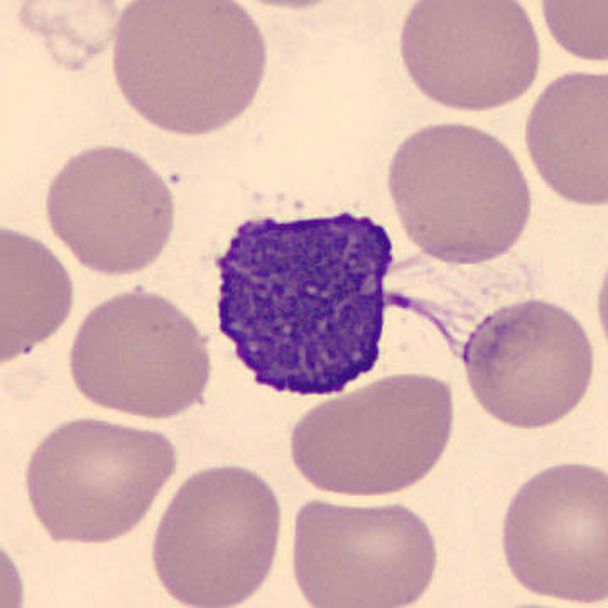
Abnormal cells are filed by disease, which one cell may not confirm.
Microscope photo of a blood film.
The cell is a lysed cell.